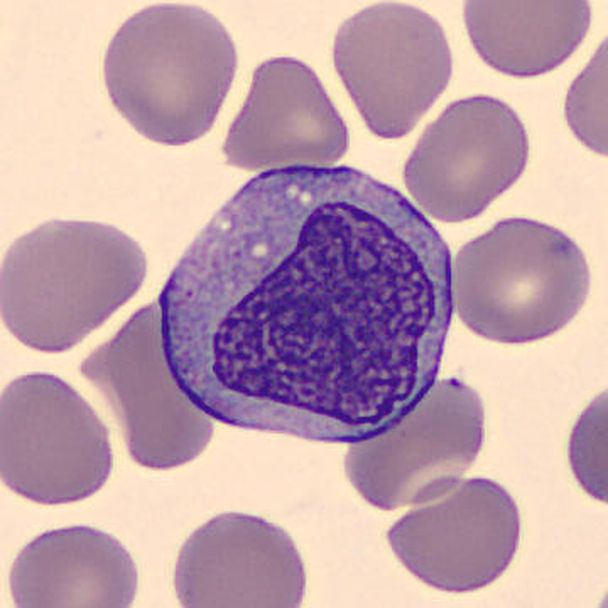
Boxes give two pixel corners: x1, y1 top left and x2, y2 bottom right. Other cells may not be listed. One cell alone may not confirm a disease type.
Blood smear, cell morphology.
Hyperbasophilic/activated lymphocyte: x1=170 y1=157 x2=459 y2=449